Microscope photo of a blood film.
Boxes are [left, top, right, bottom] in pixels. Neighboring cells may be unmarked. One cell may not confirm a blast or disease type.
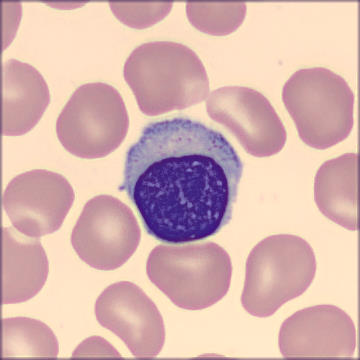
[122, 115, 243, 244]: large granular lymphocyte